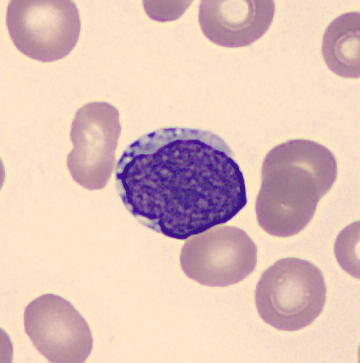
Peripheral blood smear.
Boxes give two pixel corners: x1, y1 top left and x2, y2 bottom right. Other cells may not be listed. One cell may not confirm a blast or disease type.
x1=113 y1=123 x2=248 y2=241: lymphoblast